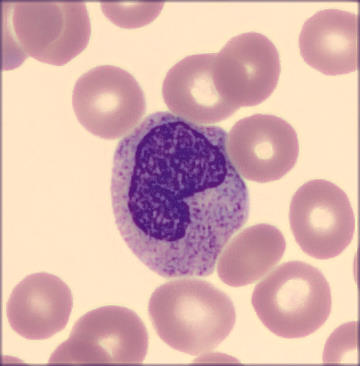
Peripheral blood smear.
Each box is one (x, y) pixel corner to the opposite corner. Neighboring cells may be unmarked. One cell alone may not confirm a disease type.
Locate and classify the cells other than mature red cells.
Metamyelocyte: (106, 110) to (247, 279)